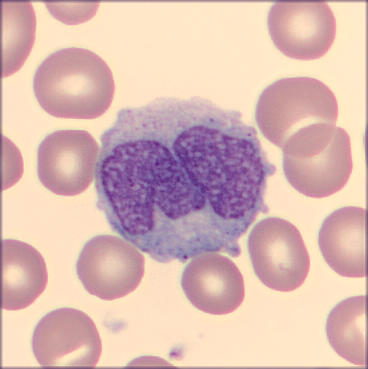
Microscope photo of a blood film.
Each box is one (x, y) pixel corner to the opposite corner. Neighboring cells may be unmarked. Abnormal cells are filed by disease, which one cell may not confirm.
(93, 95) to (272, 265): monocyte